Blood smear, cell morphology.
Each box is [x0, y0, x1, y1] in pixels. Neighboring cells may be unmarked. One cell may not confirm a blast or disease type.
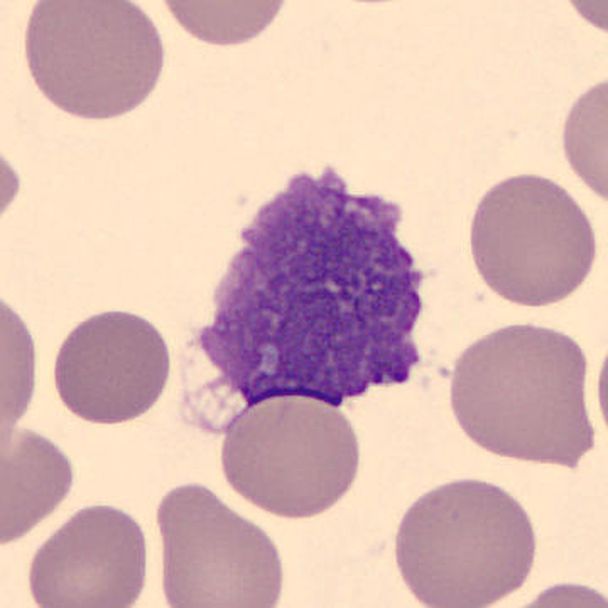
[196, 166, 425, 422]: lysed cell